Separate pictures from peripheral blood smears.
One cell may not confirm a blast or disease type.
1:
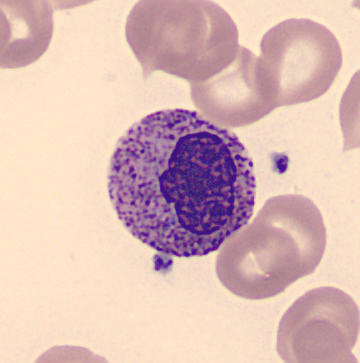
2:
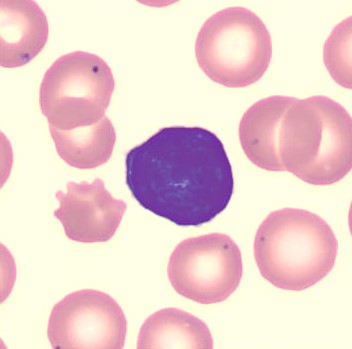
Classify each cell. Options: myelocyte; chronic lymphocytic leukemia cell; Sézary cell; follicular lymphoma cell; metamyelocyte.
1: myelocyte
2: Sézary cell